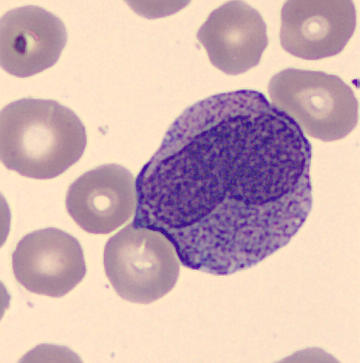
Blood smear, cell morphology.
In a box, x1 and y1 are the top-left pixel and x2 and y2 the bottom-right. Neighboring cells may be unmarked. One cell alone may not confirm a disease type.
Acute promyelocytic leukemia (AML-M3) cell: x1=133 y1=87 x2=311 y2=277